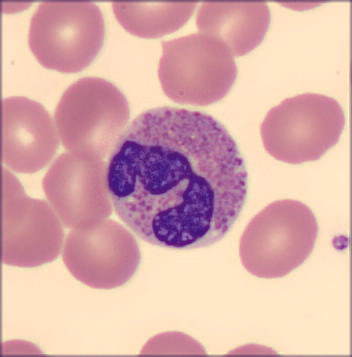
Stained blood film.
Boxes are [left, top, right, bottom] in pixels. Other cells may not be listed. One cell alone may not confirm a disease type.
Eosinophil: [105, 104, 249, 250]